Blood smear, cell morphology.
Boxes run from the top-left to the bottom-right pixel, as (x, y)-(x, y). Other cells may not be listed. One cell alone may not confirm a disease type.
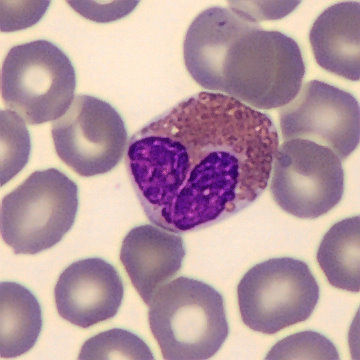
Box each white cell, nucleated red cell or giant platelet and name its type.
Eosinophil: (126, 88)-(280, 235)